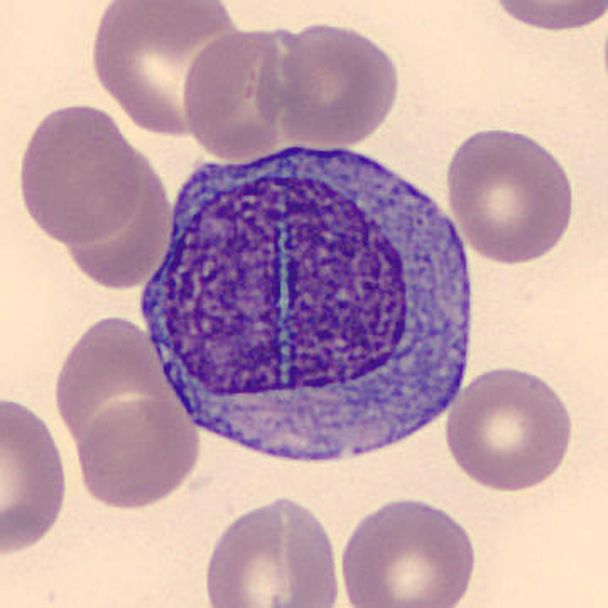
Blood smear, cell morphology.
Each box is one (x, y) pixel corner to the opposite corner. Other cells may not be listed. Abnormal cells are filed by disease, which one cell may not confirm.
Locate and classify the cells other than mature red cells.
Monoblast: (141, 142) to (476, 462)